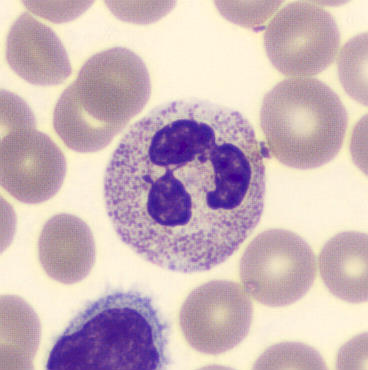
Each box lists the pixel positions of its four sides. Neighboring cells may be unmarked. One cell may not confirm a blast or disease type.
Microscope photo of a blood film.
Lymphocyte: left=44, top=272, right=192, bottom=370
Neutrophil: left=100, top=97, right=269, bottom=276